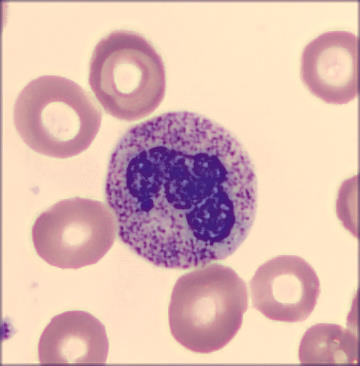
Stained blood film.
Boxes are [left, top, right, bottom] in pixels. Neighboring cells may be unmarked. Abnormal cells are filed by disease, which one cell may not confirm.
[102, 108, 259, 270]: neutrophil